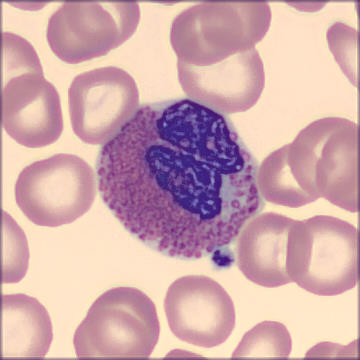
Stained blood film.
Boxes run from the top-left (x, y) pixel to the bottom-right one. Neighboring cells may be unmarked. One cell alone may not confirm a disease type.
(96, 96) to (258, 262): eosinophil